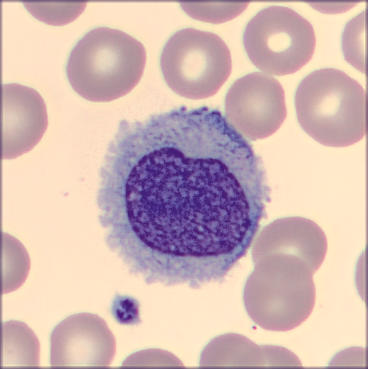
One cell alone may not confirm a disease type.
Blood smear, cell morphology.
Monocyte.